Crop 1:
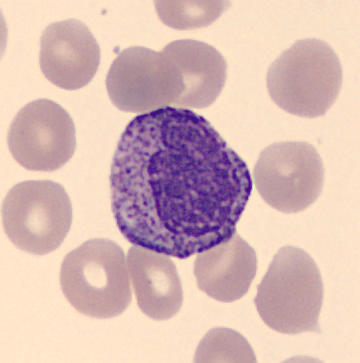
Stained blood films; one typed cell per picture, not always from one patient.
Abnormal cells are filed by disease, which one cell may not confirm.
Myelocyte.
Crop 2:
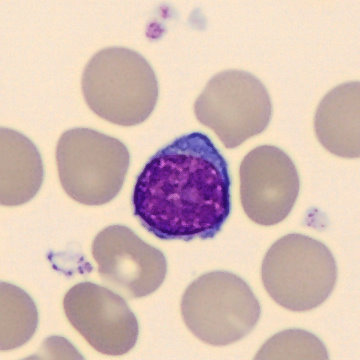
Chronic lymphocytic leukemia cell.
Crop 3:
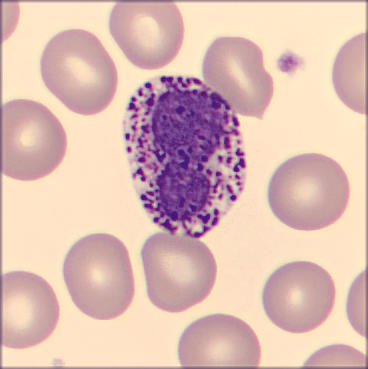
Basophil.